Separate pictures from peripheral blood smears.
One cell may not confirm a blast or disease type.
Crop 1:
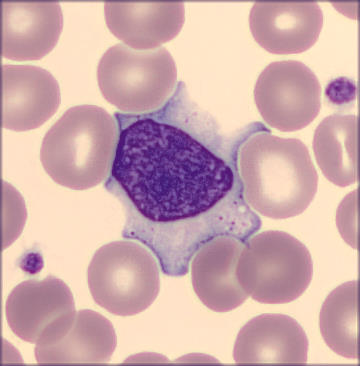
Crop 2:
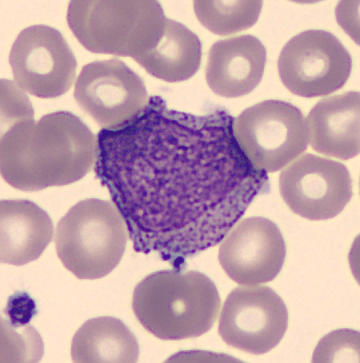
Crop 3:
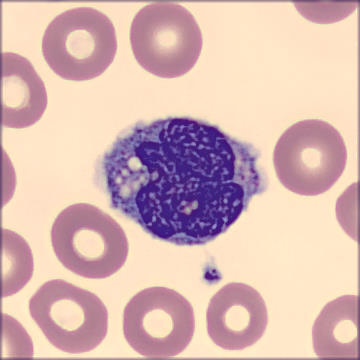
Crop 1: hyperbasophilic/activated lymphocyte
Crop 2: promyelocyte
Crop 3: monocyte